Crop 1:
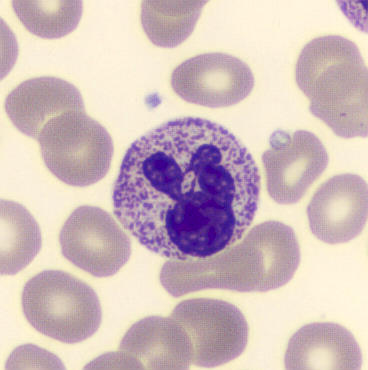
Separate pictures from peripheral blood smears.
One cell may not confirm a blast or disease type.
Neutrophil.
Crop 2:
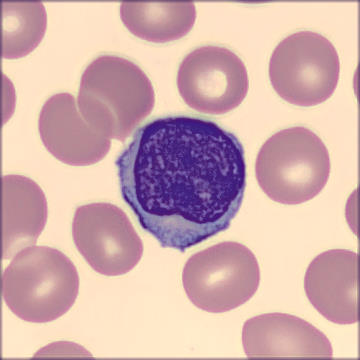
Chronic lymphocytic leukemia cell.
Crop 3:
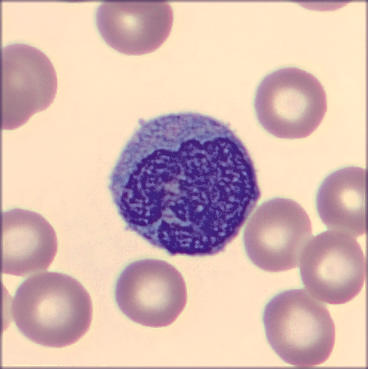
Monocyte.
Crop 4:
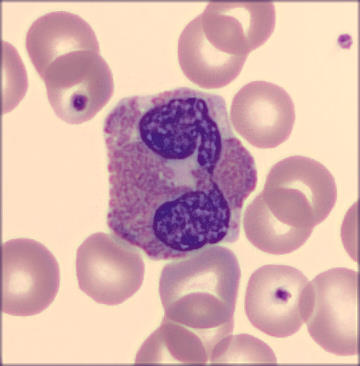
Eosinophil.
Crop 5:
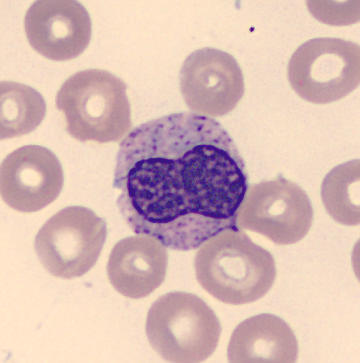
Metamyelocyte.
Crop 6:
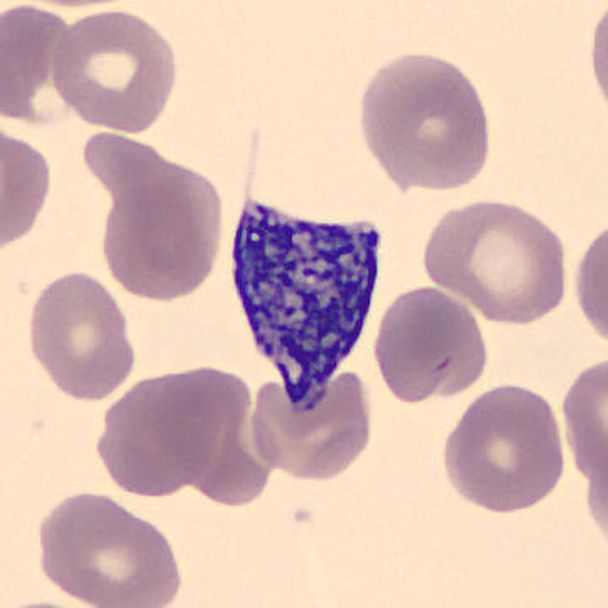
Giant platelet.